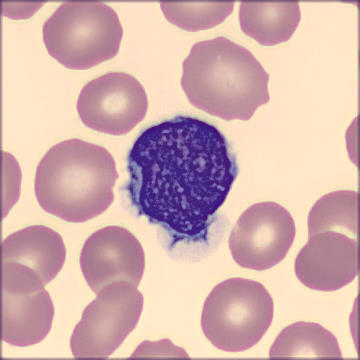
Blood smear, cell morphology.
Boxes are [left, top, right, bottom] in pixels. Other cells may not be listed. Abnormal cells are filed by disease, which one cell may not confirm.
Chronic lymphocytic leukemia cell: [125, 113, 239, 262]